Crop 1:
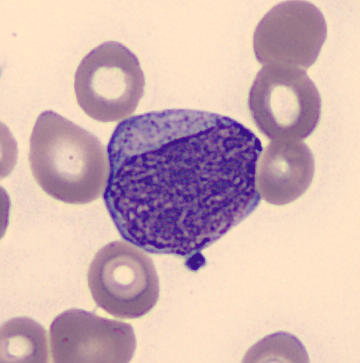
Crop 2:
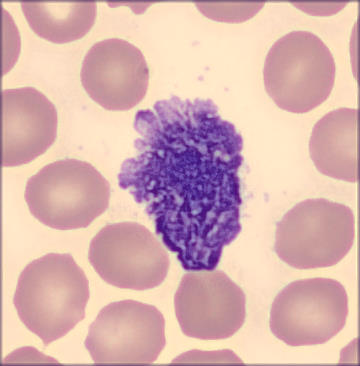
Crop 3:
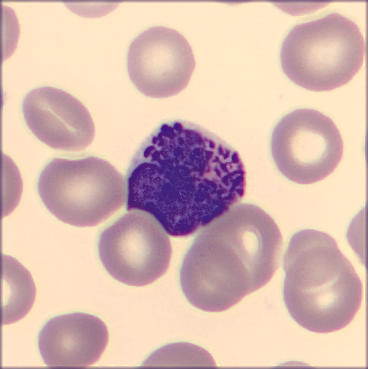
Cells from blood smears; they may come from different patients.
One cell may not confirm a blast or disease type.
Crop 1: promyelocyte
Crop 2: lysed cell
Crop 3: basophil